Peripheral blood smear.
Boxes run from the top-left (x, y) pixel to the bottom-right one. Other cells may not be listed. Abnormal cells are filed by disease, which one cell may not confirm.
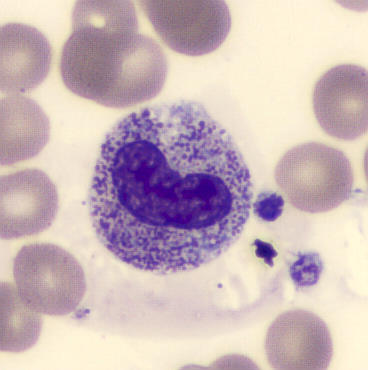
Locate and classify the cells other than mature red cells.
Metamyelocyte: (84, 98) to (255, 277)